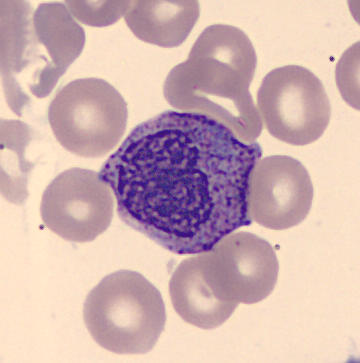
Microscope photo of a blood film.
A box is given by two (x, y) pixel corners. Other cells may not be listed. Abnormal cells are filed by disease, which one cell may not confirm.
Myelocyte: (101, 107)-(261, 253)